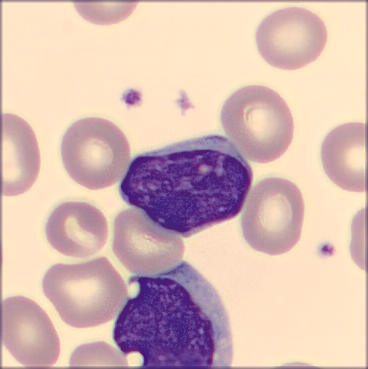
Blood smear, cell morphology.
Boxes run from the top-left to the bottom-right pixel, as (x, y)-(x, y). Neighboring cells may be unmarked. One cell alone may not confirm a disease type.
(100, 256)-(240, 369): chronic lymphocytic leukemia cell
(119, 132)-(254, 238): chronic lymphocytic leukemia cell